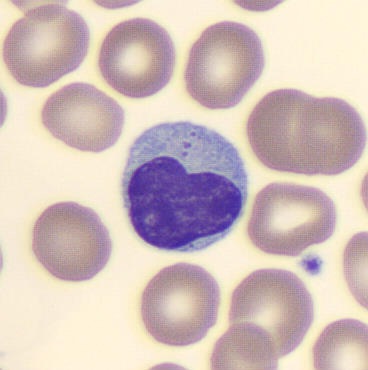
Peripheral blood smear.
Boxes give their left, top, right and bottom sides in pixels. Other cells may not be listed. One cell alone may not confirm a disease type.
Large granular lymphocyte: left=119, top=118, right=252, bottom=255